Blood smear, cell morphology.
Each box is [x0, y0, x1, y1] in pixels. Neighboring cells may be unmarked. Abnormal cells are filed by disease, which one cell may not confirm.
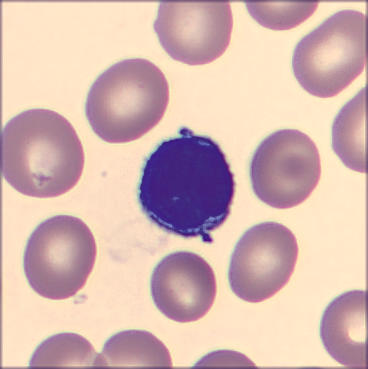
Lymphocyte: [135, 126, 235, 239]